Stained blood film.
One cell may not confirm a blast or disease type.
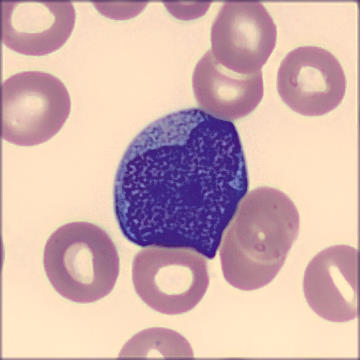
The cell is a myeloblast.